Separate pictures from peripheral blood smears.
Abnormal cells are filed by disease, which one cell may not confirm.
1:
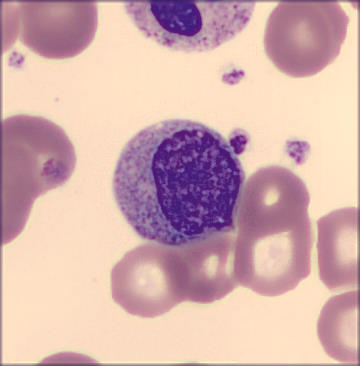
Myelocyte.
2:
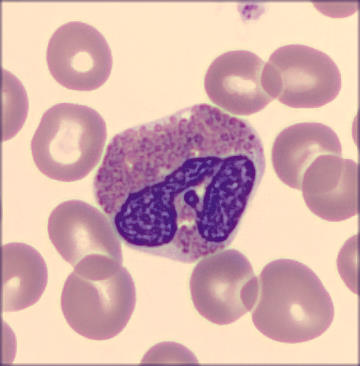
Eosinophil.
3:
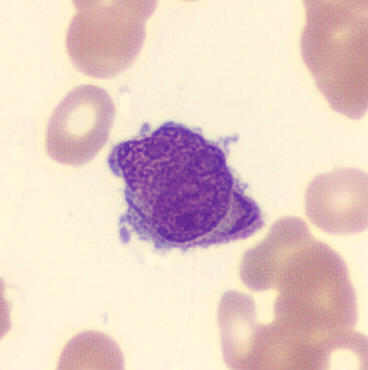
Acute promyelocytic leukemia (AML-M3) cell.
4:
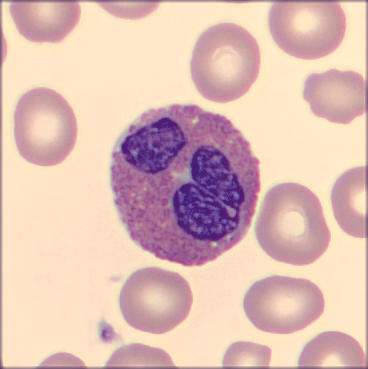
Eosinophil.
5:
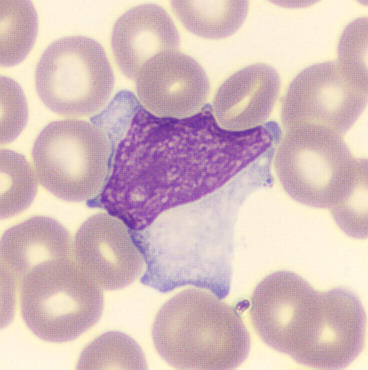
Hyperbasophilic/activated lymphocyte.
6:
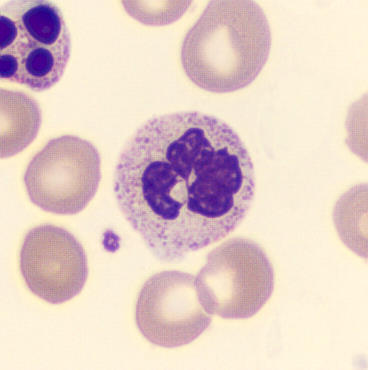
Neutrophil.